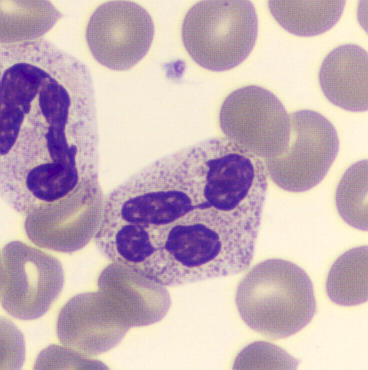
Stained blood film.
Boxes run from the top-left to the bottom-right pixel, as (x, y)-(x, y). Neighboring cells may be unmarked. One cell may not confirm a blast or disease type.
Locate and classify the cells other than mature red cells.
Neutrophil: (0, 33)-(97, 234)
Neutrophil: (97, 136)-(269, 288)